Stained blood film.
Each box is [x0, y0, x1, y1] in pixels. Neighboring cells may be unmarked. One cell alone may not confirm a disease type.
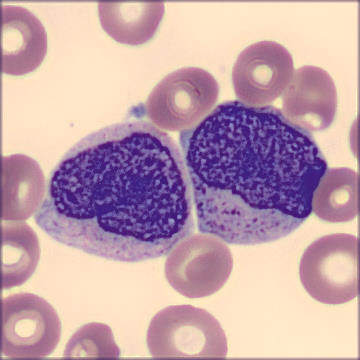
Acute promyelocytic leukemia (AML-M3) cell: [34, 117, 196, 263]
Acute promyelocytic leukemia (AML-M3) cell: [180, 99, 328, 246]